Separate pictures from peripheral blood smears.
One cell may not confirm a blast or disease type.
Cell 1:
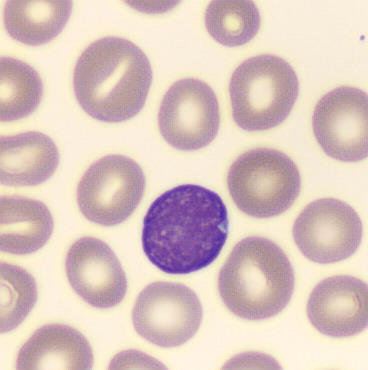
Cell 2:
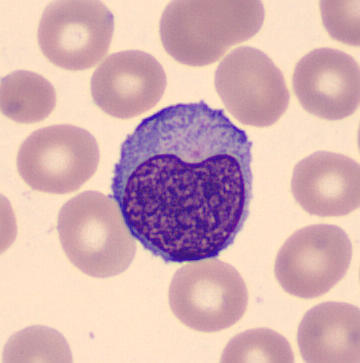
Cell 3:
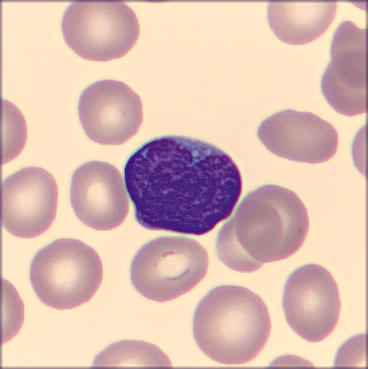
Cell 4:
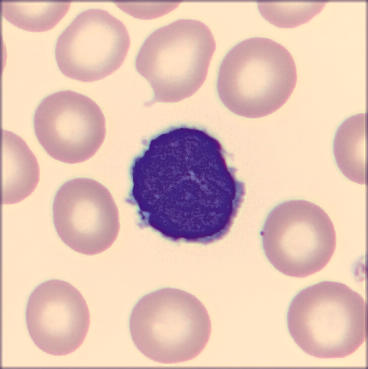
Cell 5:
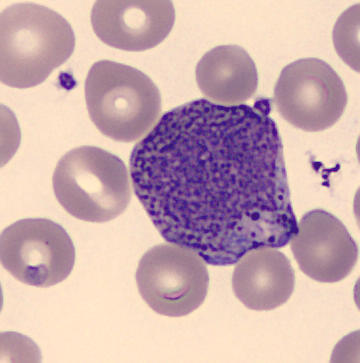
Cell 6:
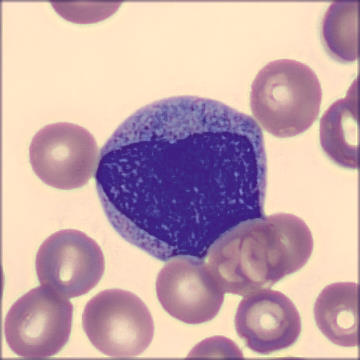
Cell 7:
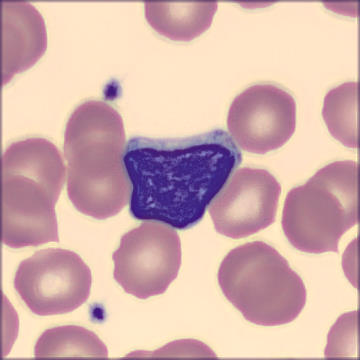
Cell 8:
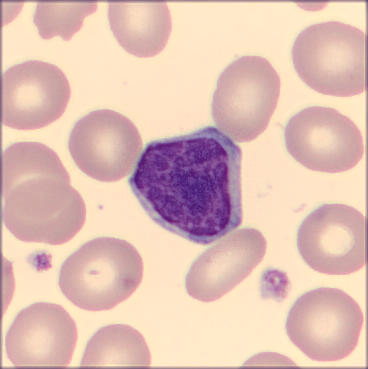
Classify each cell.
Cell 1: follicular lymphoma cell
Cell 2: hyperbasophilic/activated lymphocyte
Cell 3: lymphoblast
Cell 4: Sézary cell
Cell 5: promyelocyte
Cell 6: acute promyelocytic leukemia (AML-M3) cell
Cell 7: chronic lymphocytic leukemia cell
Cell 8: lymphocyte